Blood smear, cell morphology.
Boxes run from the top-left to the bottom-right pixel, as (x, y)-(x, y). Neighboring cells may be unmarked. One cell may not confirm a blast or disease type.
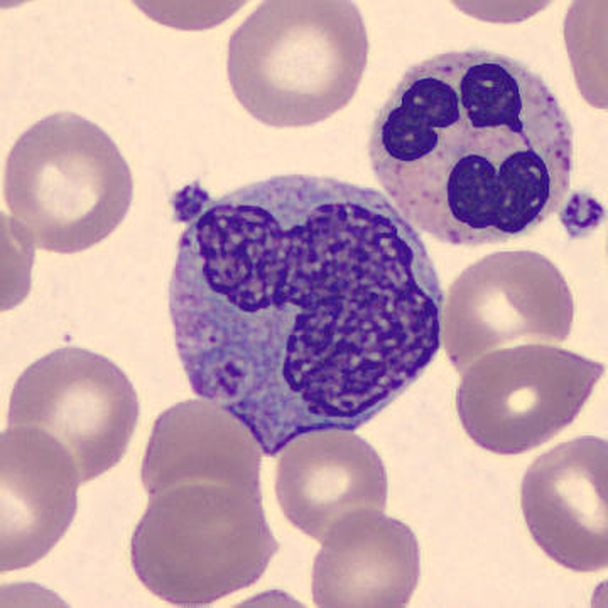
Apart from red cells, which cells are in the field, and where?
Monocyte: (163, 169)-(444, 457)
Neutrophil: (370, 42)-(572, 247)